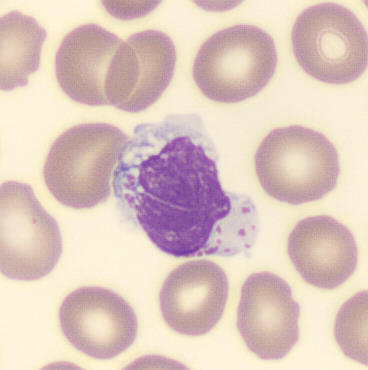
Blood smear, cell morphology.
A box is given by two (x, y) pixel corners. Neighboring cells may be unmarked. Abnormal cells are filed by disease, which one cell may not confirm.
Large granular lymphocyte: (110, 114)-(241, 260)